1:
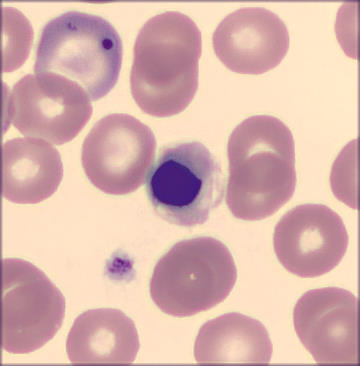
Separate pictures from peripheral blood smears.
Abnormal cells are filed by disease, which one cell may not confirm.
Erythroblast.
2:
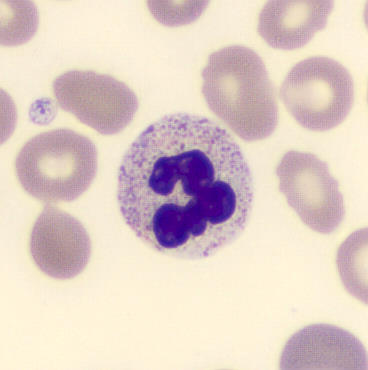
Neutrophil.
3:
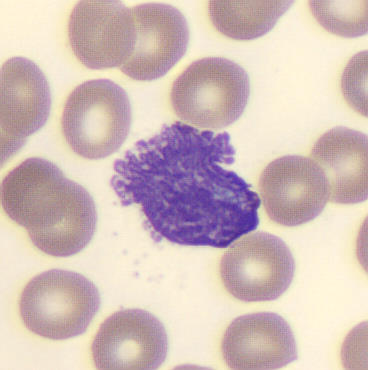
Lysed cell.
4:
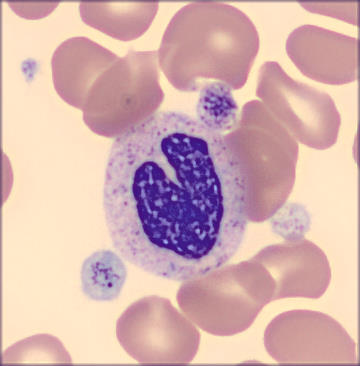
Metamyelocyte.
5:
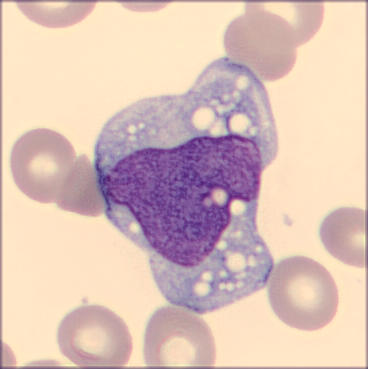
Monoblast.
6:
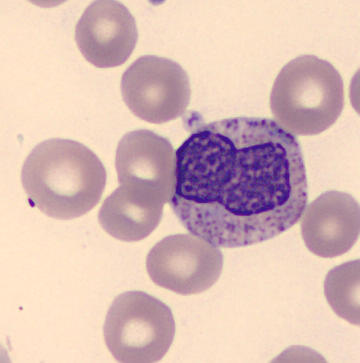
Metamyelocyte.